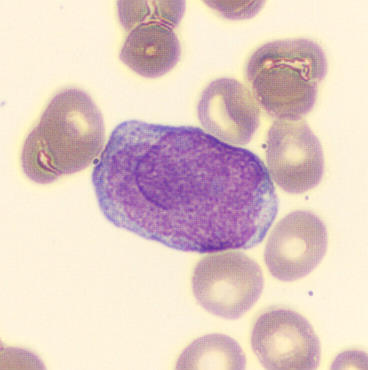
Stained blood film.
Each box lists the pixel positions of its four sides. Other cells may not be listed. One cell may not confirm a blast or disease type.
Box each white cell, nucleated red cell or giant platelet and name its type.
Acute promyelocytic leukemia (AML-M3) cell: left=87, top=115, right=281, bottom=258